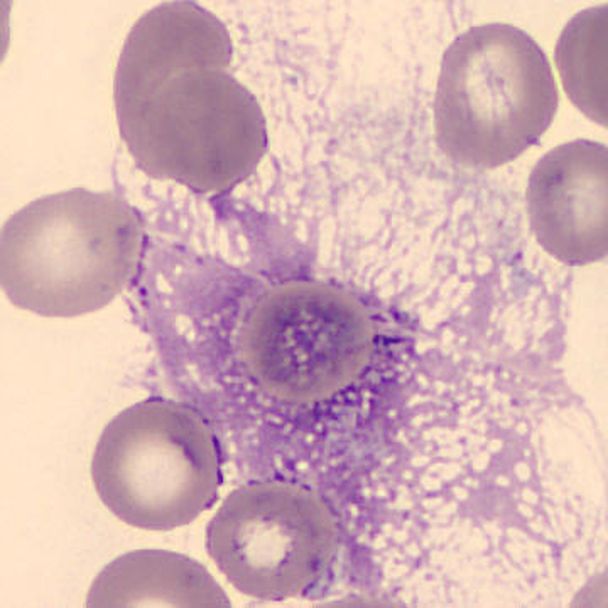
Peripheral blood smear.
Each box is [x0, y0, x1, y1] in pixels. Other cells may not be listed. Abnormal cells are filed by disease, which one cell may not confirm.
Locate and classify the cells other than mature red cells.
Lysed cell: [148, 205, 548, 545]